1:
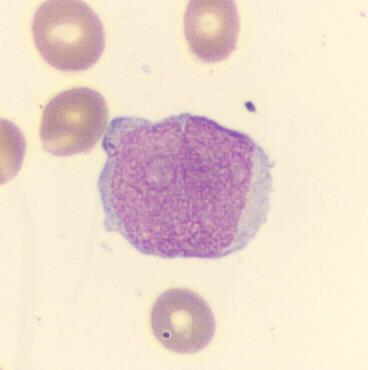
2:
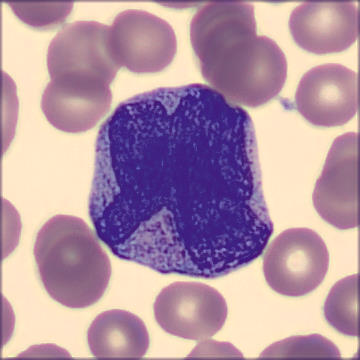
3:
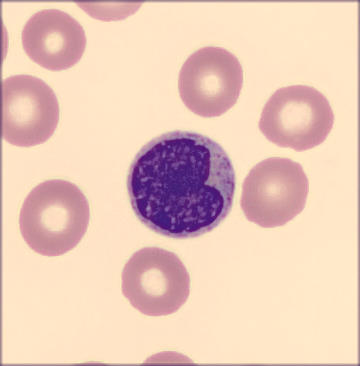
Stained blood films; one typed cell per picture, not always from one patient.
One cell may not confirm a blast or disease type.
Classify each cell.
1: acute promyelocytic leukemia (AML-M3) cell
2: acute promyelocytic leukemia (AML-M3) cell
3: metamyelocyte